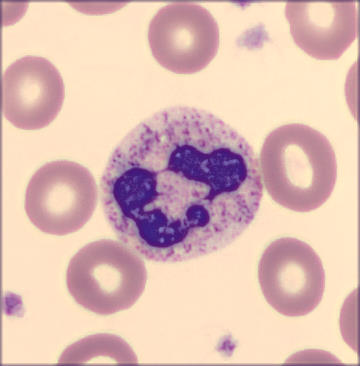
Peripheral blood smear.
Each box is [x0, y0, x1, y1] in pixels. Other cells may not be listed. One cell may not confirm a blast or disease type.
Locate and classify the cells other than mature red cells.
Neutrophil: [100, 105, 263, 264]